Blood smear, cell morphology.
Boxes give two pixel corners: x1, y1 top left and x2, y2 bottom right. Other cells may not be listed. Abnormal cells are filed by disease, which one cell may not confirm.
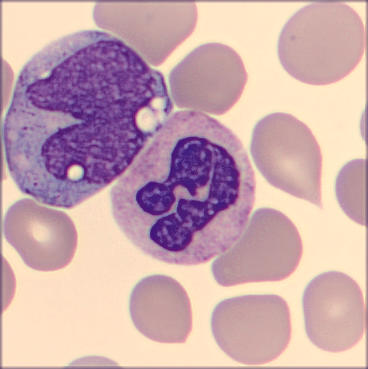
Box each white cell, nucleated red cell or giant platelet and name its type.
Monocyte: x1=2 y1=14 x2=111 y2=236
Neutrophil: x1=109 y1=109 x2=256 y2=268